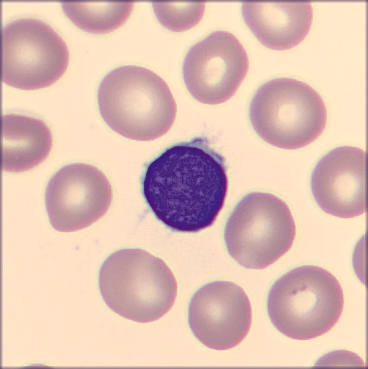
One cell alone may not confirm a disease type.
Stained blood film.
Cell type: lymphocyte.